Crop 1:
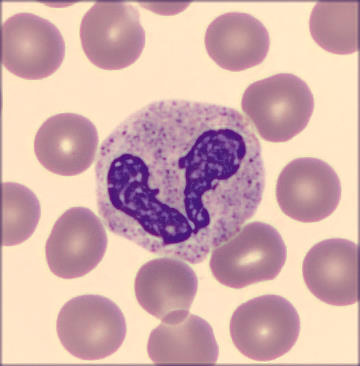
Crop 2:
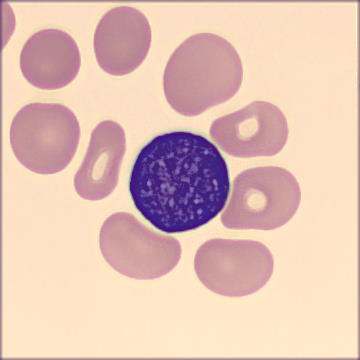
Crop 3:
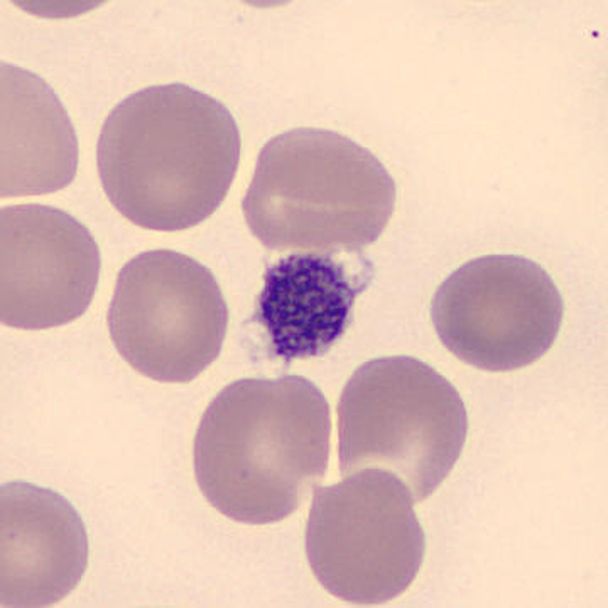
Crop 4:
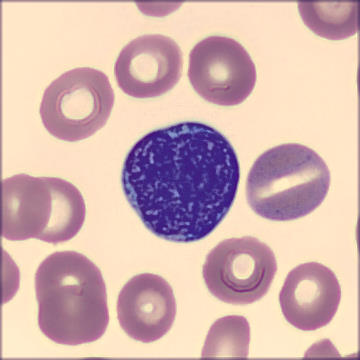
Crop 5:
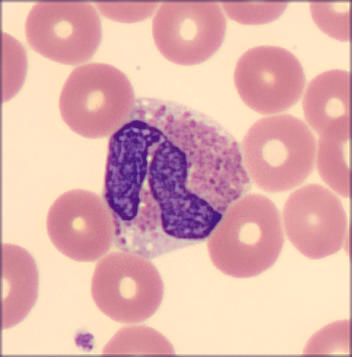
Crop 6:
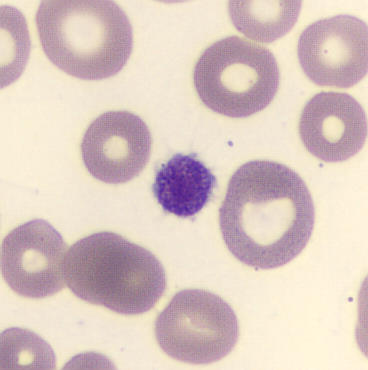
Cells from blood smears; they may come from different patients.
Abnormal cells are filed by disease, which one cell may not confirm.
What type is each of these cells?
Crop 1: neutrophil
Crop 2: lymphoblast
Crop 3: giant platelet
Crop 4: undifferentiated blast
Crop 5: eosinophil
Crop 6: giant platelet